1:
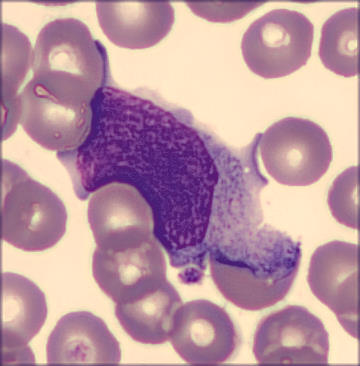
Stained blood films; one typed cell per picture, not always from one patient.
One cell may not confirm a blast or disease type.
Hyperbasophilic/activated lymphocyte.
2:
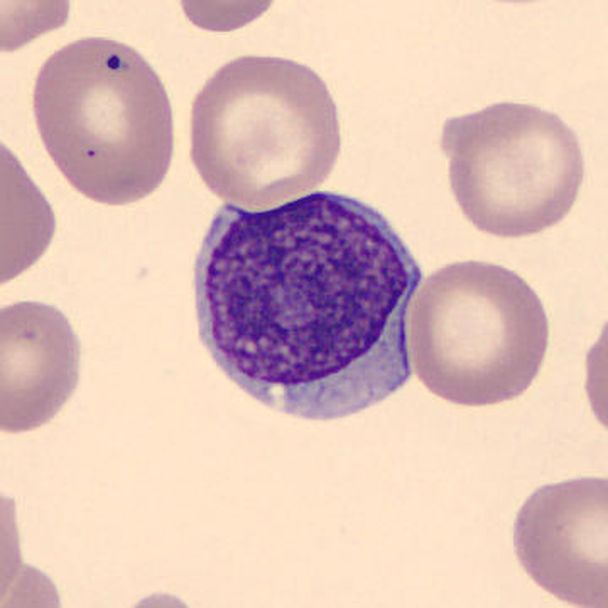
Myeloblast.